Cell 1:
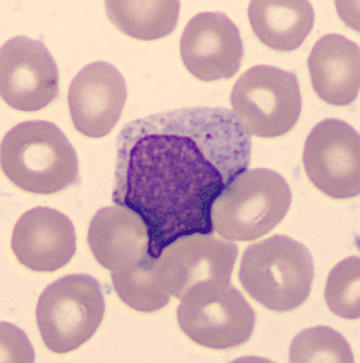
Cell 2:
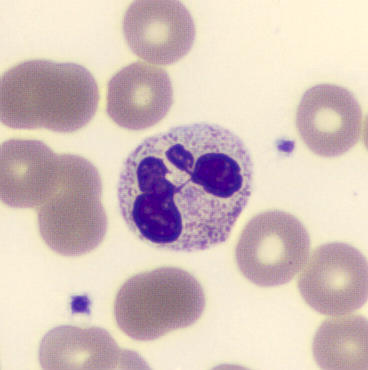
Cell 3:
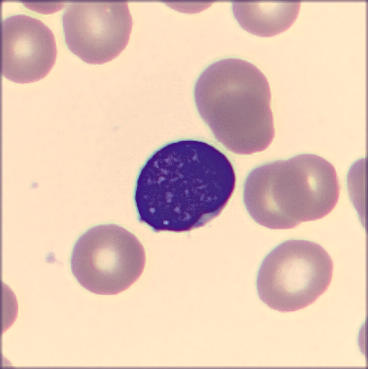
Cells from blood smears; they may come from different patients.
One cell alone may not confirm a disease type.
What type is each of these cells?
Cell 1: myelocyte
Cell 2: neutrophil
Cell 3: lymphoblast